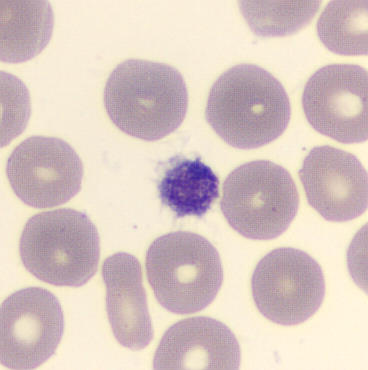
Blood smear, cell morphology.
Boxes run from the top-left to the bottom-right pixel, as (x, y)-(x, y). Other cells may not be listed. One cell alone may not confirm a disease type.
Giant platelet: (149, 154)-(224, 231)